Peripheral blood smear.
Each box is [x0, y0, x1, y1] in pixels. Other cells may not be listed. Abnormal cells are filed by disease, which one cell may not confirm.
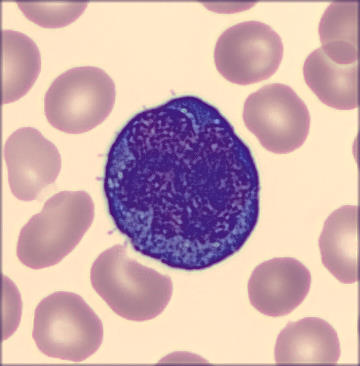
Hyperbasophilic/activated lymphocyte: [100, 95, 262, 273]